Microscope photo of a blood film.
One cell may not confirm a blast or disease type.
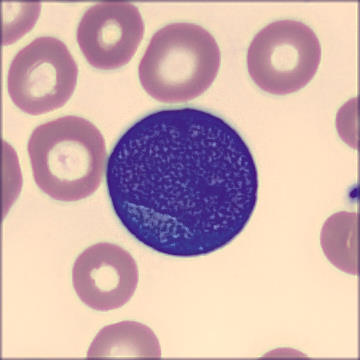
This is a myeloblast.